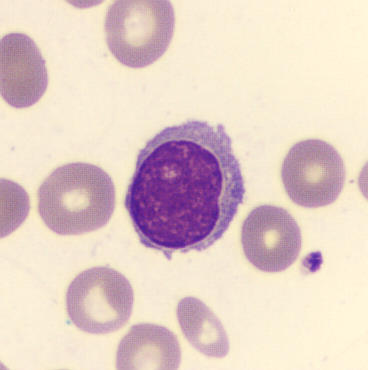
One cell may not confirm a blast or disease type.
Peripheral blood smear.
Lymphocyte.